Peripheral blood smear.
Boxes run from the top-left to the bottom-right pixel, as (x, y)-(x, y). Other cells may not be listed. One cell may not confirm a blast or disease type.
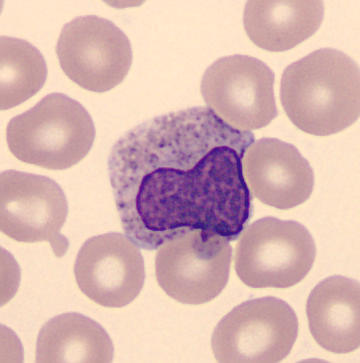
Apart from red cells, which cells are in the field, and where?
Metamyelocyte: (106, 103)-(257, 256)